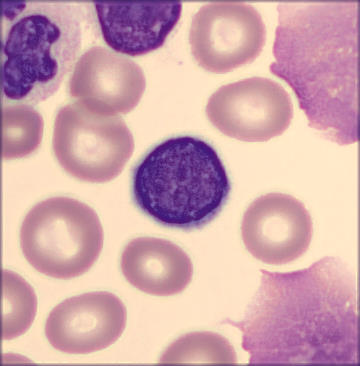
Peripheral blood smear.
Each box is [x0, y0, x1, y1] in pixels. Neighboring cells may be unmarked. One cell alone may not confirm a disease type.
[89, 1, 185, 55]: chronic lymphocytic leukemia cell
[129, 133, 231, 231]: chronic lymphocytic leukemia cell